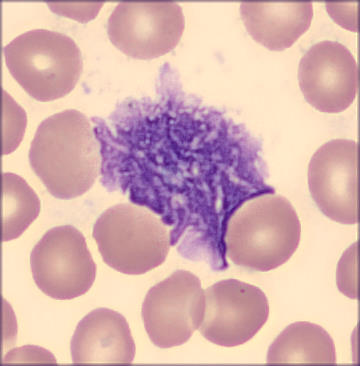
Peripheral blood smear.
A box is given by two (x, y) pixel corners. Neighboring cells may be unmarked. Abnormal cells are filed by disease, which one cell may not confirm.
(94, 74)-(270, 268): lysed cell